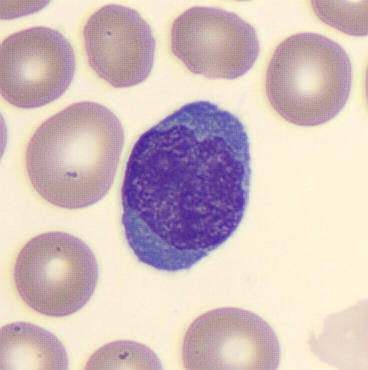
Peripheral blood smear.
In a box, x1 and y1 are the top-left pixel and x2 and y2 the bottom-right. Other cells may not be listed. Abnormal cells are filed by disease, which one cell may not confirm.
Hyperbasophilic/activated lymphocyte: x1=117 y1=99 x2=258 y2=274